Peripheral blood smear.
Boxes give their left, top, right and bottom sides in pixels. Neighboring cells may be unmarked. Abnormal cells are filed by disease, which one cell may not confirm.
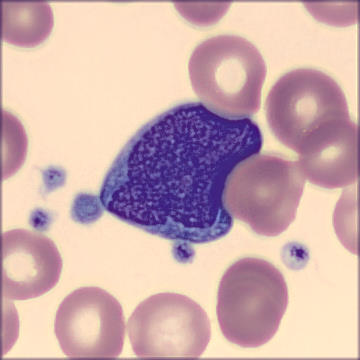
Myeloblast: left=99, top=98, right=262, bottom=245